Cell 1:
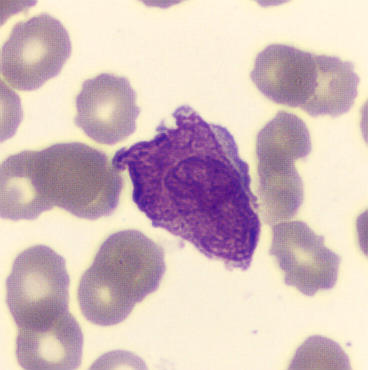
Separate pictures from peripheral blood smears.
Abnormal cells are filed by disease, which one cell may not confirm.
Acute promyelocytic leukemia (AML-M3) cell.
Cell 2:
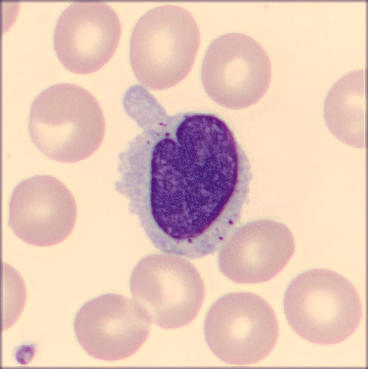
Large granular lymphocyte.
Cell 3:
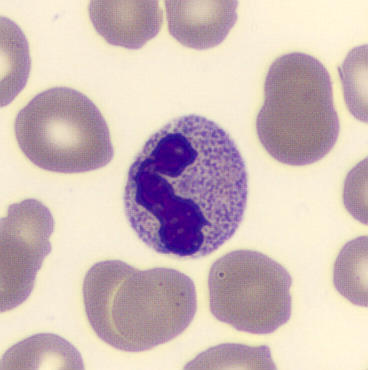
Neutrophil.